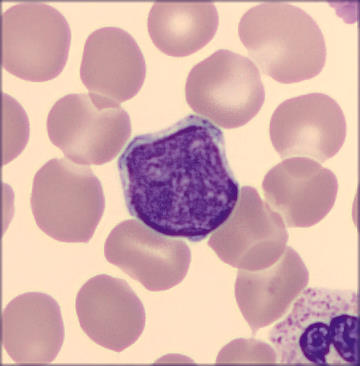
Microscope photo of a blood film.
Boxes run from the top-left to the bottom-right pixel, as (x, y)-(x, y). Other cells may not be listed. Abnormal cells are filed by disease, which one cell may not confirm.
Chronic lymphocytic leukemia cell: (119, 114)-(238, 241)